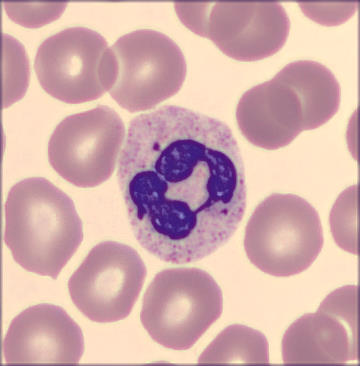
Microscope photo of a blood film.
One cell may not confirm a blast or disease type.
Cell type: neutrophil.